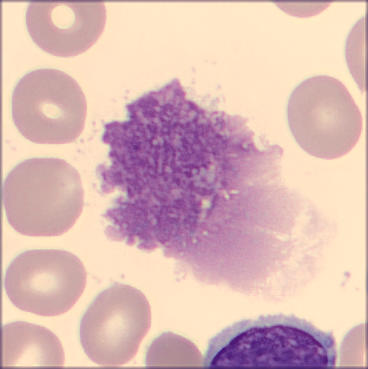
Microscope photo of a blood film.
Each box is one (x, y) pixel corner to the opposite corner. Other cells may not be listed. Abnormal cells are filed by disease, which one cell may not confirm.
Lysed cell: (99, 80) to (284, 297)